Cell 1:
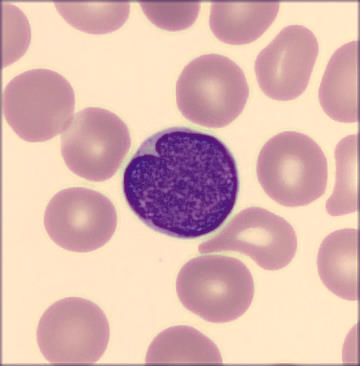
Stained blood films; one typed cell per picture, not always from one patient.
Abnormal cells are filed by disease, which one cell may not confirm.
Follicular lymphoma cell.
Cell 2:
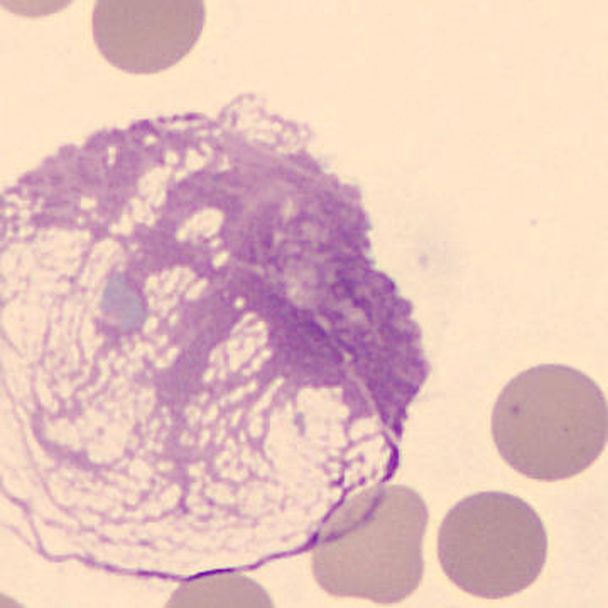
Lysed cell.
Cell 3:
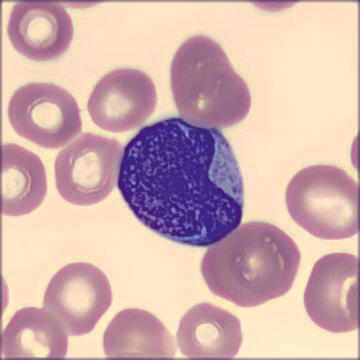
Myeloblast.
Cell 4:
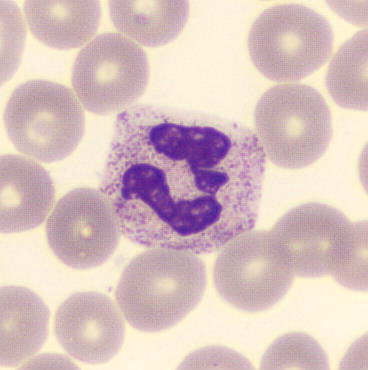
Neutrophil.
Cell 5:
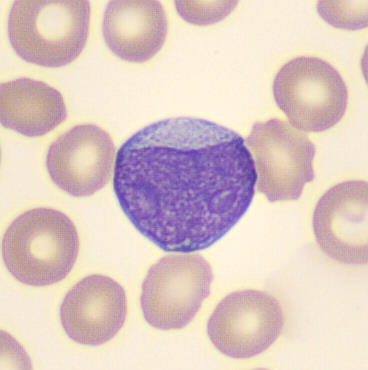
Myeloblast.
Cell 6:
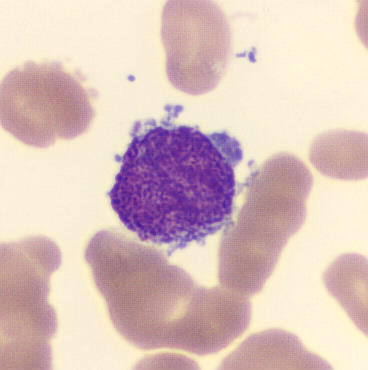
Acute promyelocytic leukemia (AML-M3) cell.
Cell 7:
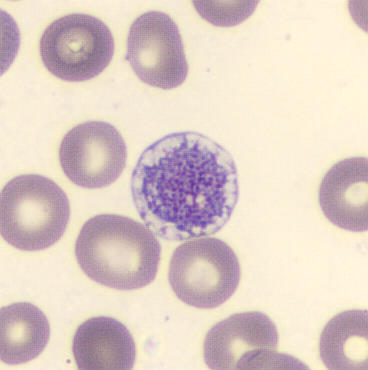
Giant platelet.
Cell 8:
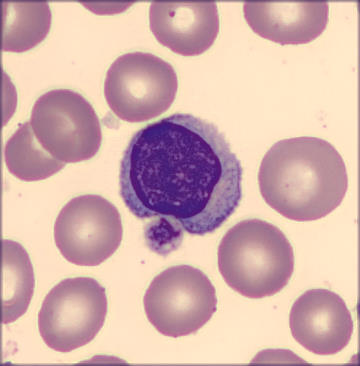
Large granular lymphocyte.